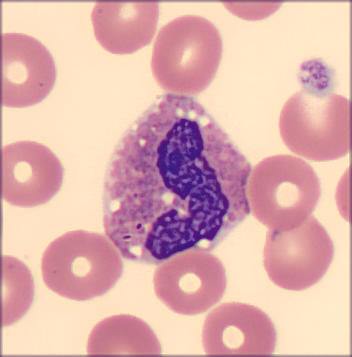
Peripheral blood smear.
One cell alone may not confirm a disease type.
Eosinophil.